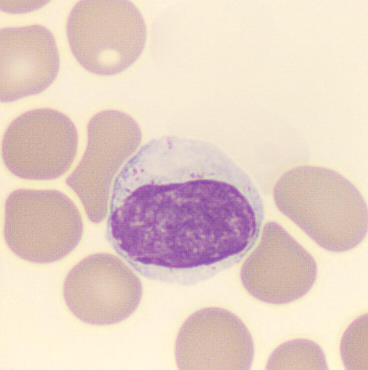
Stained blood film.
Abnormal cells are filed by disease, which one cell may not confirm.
Large granular lymphocyte.